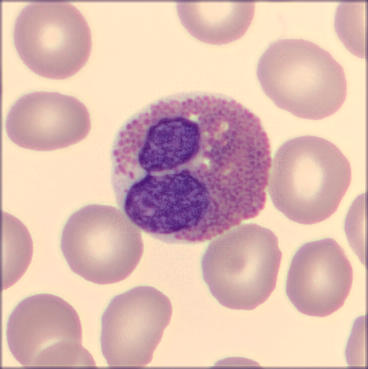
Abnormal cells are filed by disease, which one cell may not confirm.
Blood smear, cell morphology.
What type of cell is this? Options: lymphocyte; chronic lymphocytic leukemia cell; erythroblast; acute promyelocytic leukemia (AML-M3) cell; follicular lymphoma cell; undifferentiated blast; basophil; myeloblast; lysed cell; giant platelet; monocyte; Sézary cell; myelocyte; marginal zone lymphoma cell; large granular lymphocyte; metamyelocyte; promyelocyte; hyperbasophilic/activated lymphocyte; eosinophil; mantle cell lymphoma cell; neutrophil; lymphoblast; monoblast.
Eosinophil.